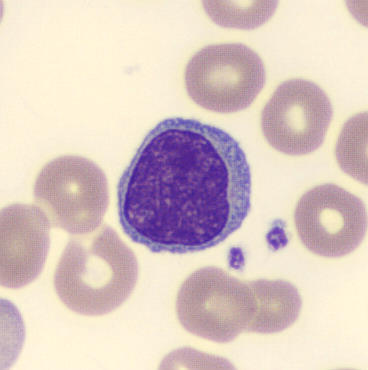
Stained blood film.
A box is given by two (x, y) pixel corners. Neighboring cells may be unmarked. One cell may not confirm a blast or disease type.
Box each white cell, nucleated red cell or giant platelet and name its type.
Marginal zone lymphoma cell: (115, 116)-(255, 256)